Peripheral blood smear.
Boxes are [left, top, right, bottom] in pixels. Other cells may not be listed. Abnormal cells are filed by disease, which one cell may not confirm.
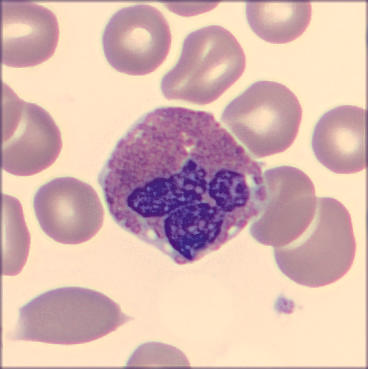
Eosinophil: [98, 104, 262, 266]